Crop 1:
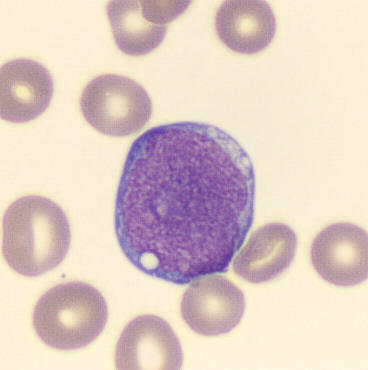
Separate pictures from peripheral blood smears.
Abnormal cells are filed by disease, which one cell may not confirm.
Undifferentiated blast.
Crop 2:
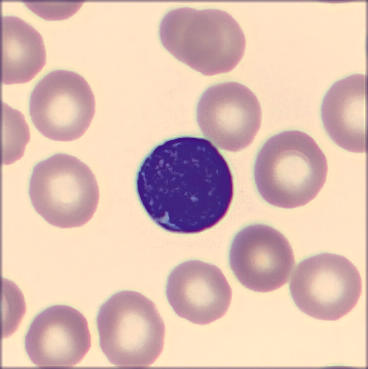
Lymphoblast.
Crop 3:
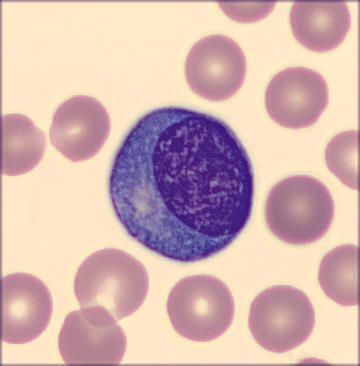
Hyperbasophilic/activated lymphocyte.